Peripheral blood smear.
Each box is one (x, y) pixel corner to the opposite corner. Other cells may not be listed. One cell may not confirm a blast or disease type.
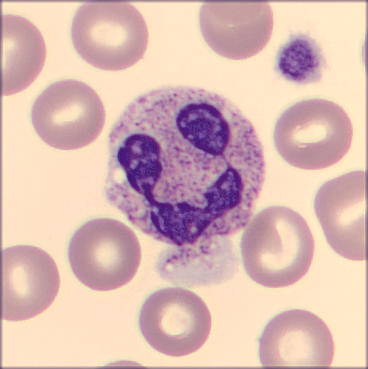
Neutrophil: (105, 84) to (264, 287)